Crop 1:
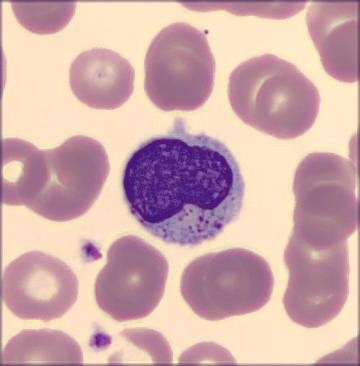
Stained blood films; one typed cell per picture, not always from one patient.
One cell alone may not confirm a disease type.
Large granular lymphocyte.
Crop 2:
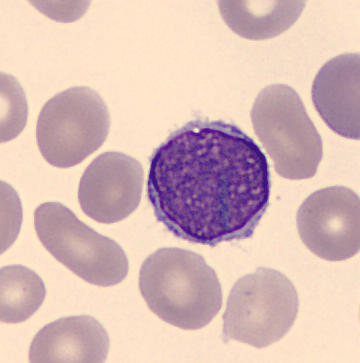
Mantle cell lymphoma cell.